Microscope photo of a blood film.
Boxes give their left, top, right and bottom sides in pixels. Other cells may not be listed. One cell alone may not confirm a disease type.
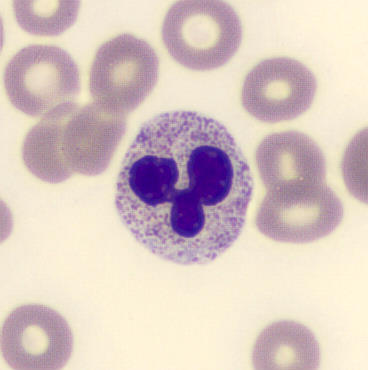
Neutrophil: left=113, top=108, right=256, bottom=268